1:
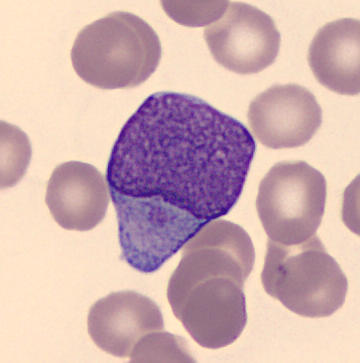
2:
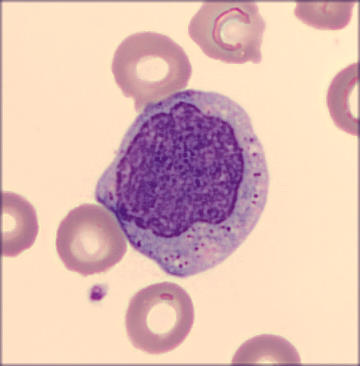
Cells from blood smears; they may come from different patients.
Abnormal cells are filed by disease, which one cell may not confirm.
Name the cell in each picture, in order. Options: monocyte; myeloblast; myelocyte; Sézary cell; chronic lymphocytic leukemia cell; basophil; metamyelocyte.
1: myeloblast
2: monocyte